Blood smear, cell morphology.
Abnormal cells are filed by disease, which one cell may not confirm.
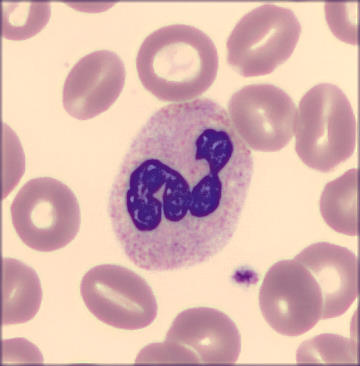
Neutrophil.